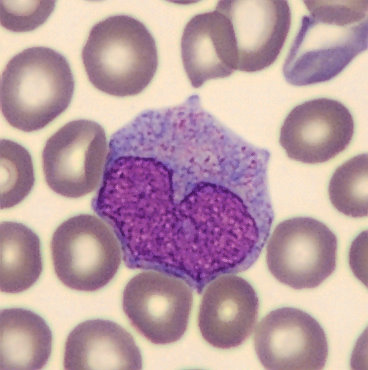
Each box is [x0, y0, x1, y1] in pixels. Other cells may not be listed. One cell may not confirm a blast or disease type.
Stained blood film.
[90, 97, 274, 294]: monocyte